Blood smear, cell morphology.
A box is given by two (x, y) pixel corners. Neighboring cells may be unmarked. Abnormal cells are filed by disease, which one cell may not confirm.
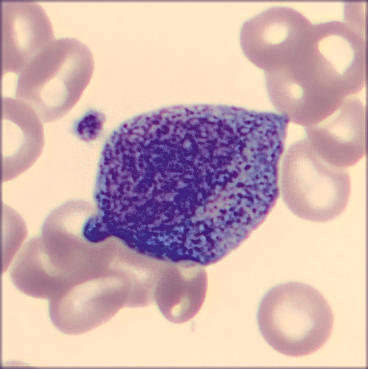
(91, 99)-(285, 268): promyelocyte